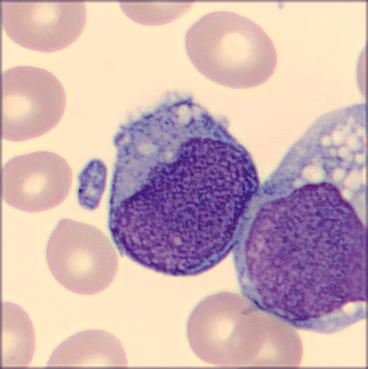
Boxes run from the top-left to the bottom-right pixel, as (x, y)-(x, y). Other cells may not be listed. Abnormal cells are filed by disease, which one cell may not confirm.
Stained blood film.
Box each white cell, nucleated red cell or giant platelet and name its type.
Monoblast: (103, 92)-(260, 279)
Monoblast: (238, 97)-(357, 319)